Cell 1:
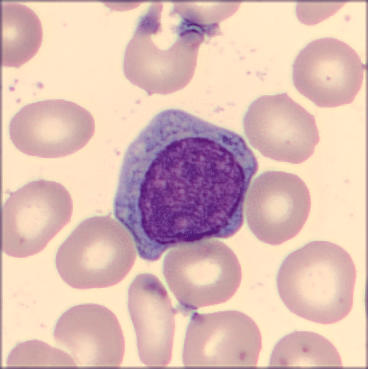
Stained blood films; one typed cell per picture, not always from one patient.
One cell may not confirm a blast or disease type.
Hyperbasophilic/activated lymphocyte.
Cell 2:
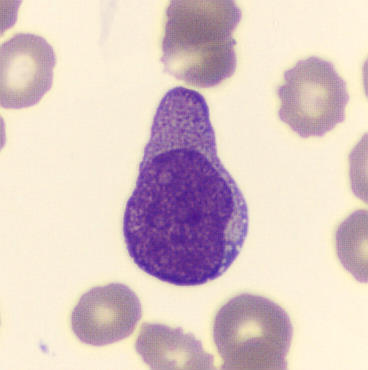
Acute promyelocytic leukemia (AML-M3) cell.